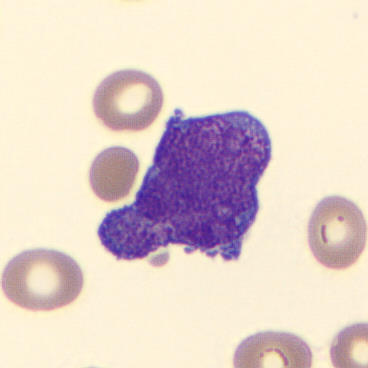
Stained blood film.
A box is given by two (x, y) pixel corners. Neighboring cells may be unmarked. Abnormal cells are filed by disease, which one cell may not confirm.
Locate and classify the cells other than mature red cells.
Acute promyelocytic leukemia (AML-M3) cell: (95, 106)-(274, 265)